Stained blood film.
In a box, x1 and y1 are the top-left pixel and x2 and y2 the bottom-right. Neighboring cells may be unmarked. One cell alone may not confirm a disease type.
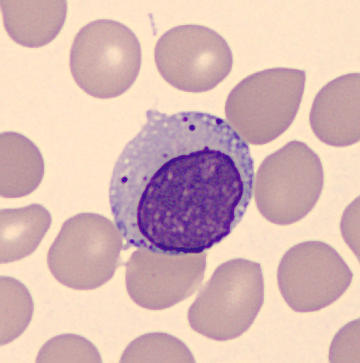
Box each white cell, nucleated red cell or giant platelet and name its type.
Large granular lymphocyte: x1=107 y1=109 x2=253 y2=259